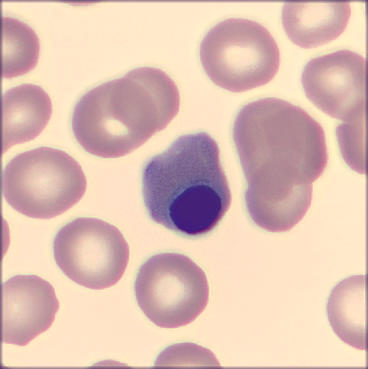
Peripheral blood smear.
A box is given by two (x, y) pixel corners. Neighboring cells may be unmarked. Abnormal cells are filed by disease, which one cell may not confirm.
Erythroblast: (140, 131)-(231, 237)